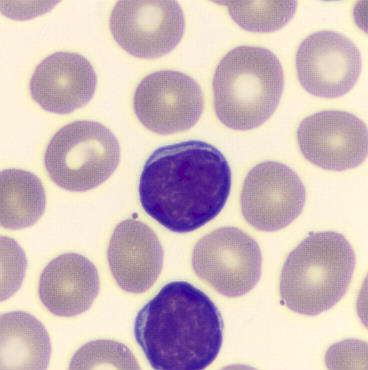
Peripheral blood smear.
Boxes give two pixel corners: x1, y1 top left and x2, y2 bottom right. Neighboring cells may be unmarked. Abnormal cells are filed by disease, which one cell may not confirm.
Chronic lymphocytic leukemia cell: x1=131 y1=278 x2=226 y2=369
Chronic lymphocytic leukemia cell: x1=136 y1=135 x2=235 y2=234